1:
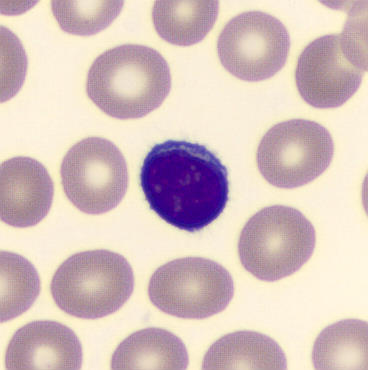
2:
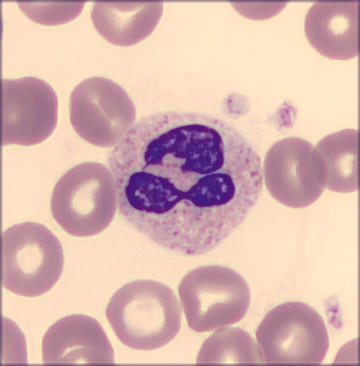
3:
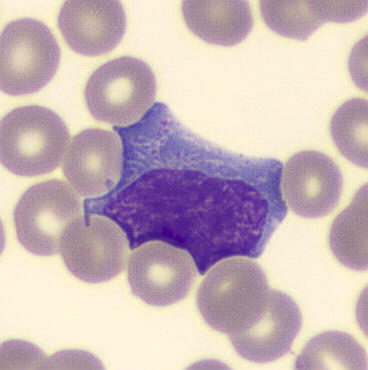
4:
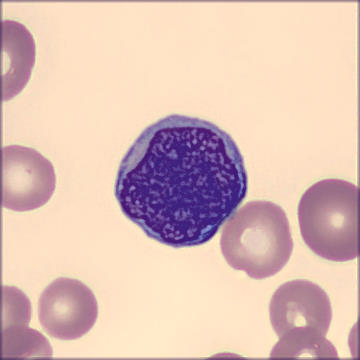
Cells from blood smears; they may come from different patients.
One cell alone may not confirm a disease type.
1: lymphocyte
2: neutrophil
3: hyperbasophilic/activated lymphocyte
4: undifferentiated blast